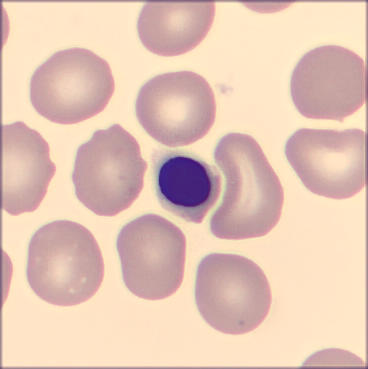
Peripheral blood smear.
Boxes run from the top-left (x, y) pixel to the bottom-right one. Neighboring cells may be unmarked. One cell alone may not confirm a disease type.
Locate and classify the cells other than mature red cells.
Erythroblast: (152, 153) to (224, 222)